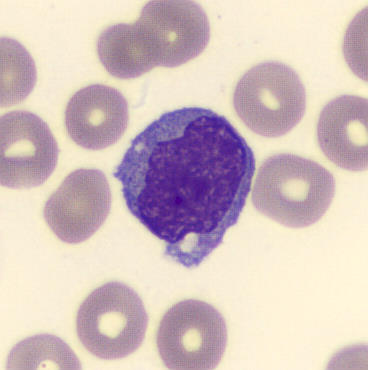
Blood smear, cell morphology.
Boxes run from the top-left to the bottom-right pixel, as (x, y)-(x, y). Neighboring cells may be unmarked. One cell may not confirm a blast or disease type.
(114, 105)-(258, 269): monocyte